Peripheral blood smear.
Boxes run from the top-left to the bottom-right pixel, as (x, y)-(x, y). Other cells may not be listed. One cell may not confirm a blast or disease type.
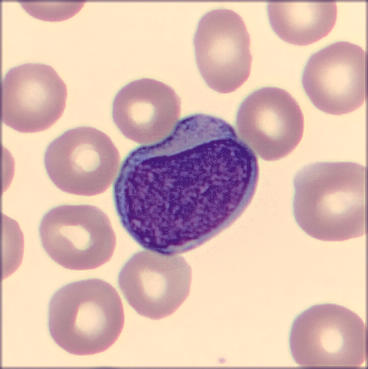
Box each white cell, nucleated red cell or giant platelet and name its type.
Lymphocyte: (113, 112)-(261, 257)